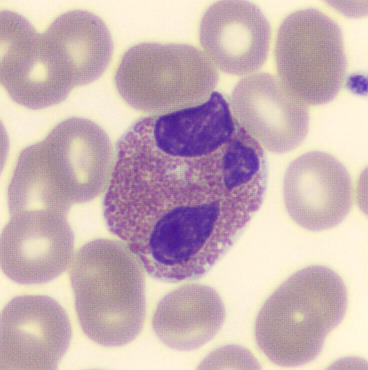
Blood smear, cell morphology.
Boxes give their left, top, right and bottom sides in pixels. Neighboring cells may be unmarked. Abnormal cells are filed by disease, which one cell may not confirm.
left=99, top=91, right=272, bottom=284: eosinophil